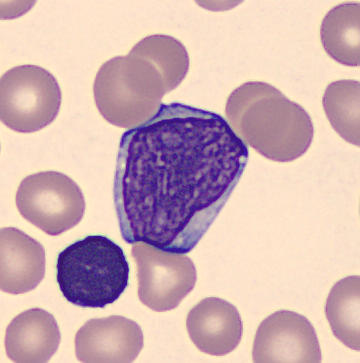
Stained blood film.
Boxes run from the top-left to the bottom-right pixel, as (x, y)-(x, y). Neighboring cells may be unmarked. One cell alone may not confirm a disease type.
(110, 100)-(248, 256): lymphoblast